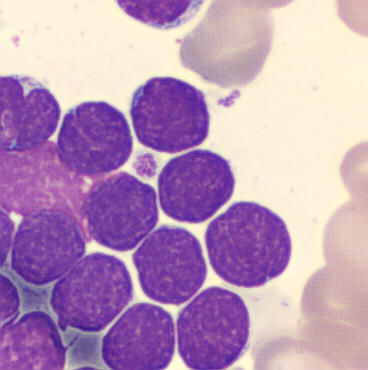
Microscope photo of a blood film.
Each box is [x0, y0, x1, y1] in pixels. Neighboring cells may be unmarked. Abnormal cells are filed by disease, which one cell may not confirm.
11 cells are marked: follicular lymphoma cell (10) and lysed cell (1).
Lysed cell: [1, 142, 76, 202]
Follicular lymphoma cell: [8, 207, 76, 272]
Follicular lymphoma cell: [45, 253, 125, 323]
Follicular lymphoma cell: [51, 83, 119, 177]
Follicular lymphoma cell: [83, 172, 159, 251]
Follicular lymphoma cell: [108, 301, 154, 370]
Follicular lymphoma cell: [127, 74, 211, 154]
Follicular lymphoma cell: [137, 227, 190, 292]
Follicular lymphoma cell: [158, 147, 235, 224]
Follicular lymphoma cell: [178, 301, 246, 370]
Follicular lymphoma cell: [204, 198, 294, 288]